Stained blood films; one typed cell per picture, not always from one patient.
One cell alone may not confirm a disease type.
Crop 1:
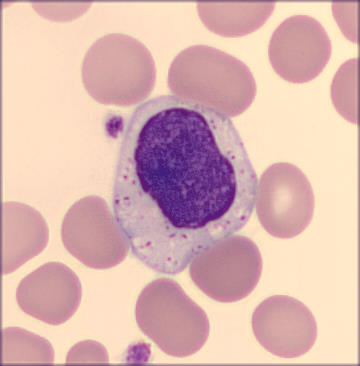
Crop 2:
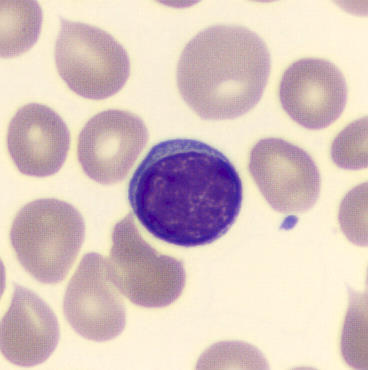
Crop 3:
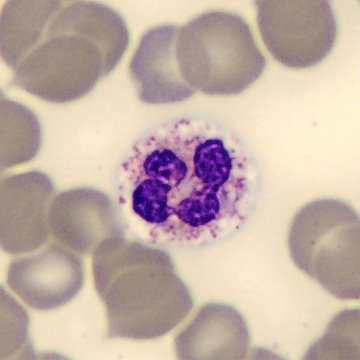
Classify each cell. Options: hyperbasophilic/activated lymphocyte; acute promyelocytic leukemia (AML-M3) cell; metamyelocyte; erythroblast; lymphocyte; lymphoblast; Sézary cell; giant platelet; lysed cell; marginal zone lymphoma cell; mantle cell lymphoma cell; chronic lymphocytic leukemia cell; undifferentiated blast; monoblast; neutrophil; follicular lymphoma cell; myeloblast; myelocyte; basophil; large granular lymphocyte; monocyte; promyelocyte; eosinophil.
Crop 1: large granular lymphocyte
Crop 2: marginal zone lymphoma cell
Crop 3: neutrophil